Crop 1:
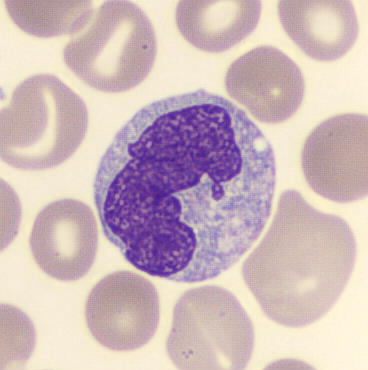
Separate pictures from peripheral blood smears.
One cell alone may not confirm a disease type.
Monocyte.
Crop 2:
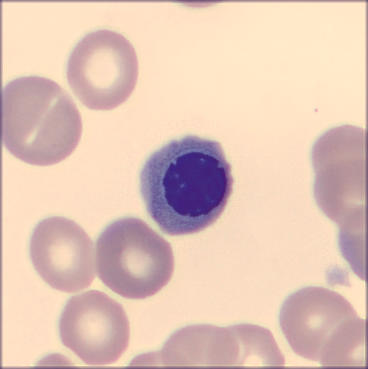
Erythroblast.